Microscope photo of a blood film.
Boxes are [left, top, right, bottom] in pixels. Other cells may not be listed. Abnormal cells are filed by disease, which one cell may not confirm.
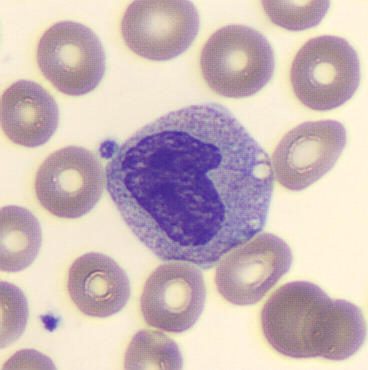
Metamyelocyte: [100, 100, 277, 270]